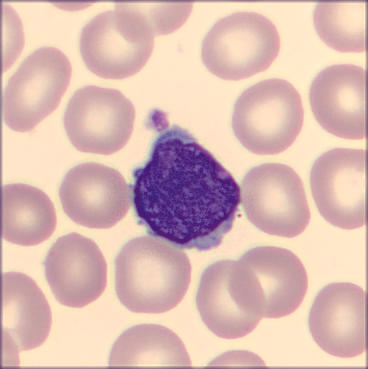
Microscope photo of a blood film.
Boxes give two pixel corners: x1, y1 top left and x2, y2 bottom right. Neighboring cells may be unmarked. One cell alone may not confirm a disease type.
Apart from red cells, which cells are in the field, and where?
Sézary cell: x1=129 y1=123 x2=241 y2=251